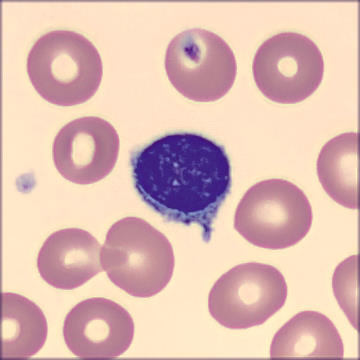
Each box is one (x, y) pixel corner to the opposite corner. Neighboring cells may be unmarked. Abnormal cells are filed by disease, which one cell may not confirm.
Blood smear, cell morphology.
Chronic lymphocytic leukemia cell: (129, 129) to (233, 227)